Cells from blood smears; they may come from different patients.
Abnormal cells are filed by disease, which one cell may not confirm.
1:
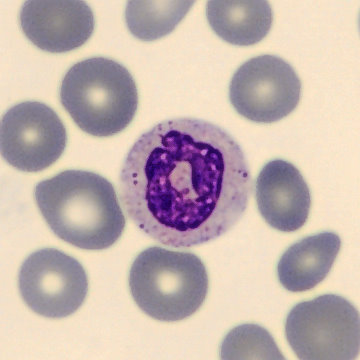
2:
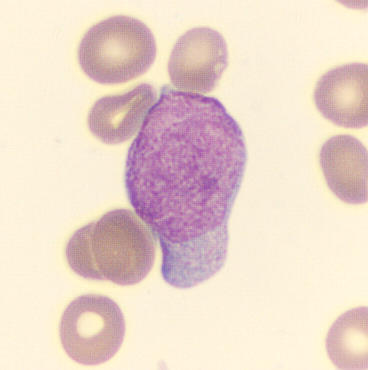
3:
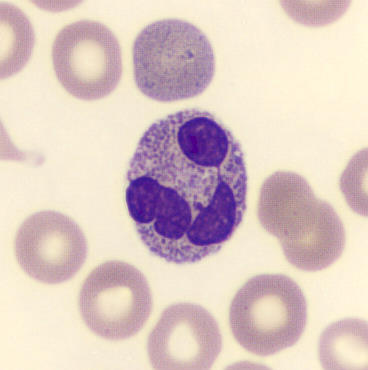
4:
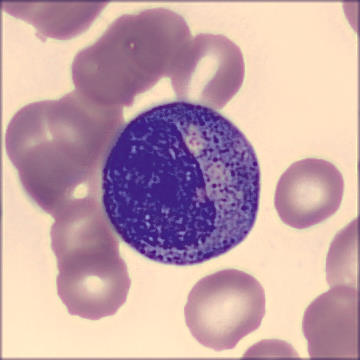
1: neutrophil
2: acute promyelocytic leukemia (AML-M3) cell
3: neutrophil
4: promyelocyte